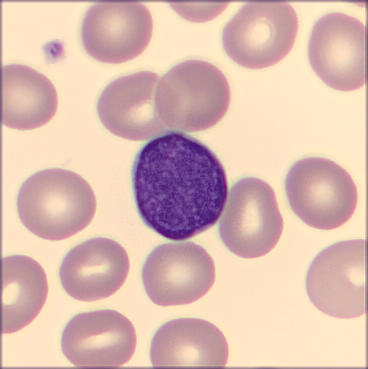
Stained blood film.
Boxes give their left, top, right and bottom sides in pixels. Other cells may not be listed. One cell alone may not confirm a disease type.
Follicular lymphoma cell: left=129, top=131, right=227, bottom=240